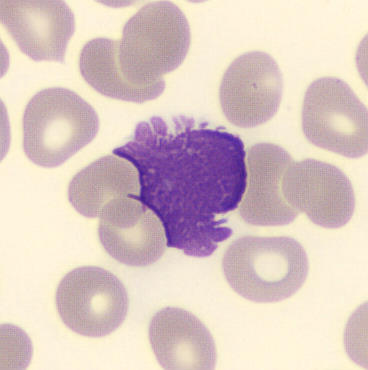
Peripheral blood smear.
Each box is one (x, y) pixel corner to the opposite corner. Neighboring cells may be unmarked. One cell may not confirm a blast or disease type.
Lysed cell: (113, 110) to (249, 257)